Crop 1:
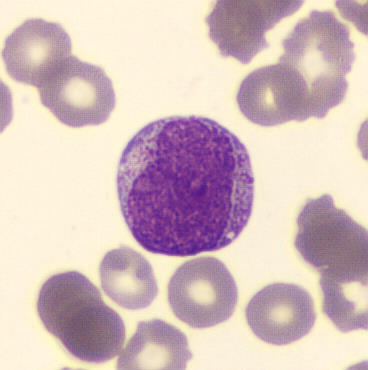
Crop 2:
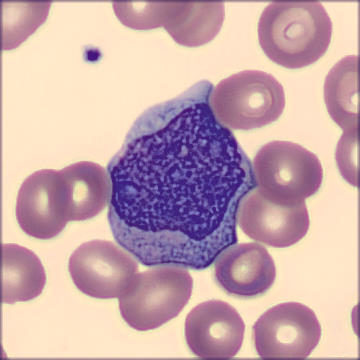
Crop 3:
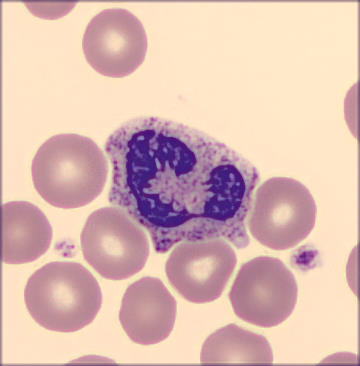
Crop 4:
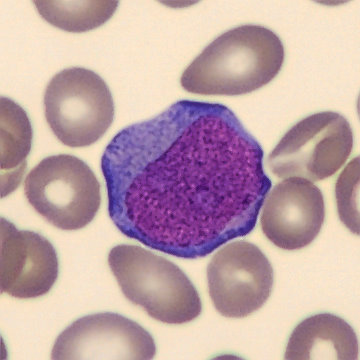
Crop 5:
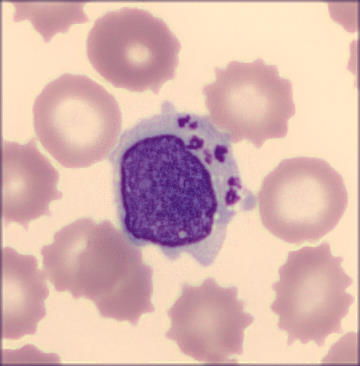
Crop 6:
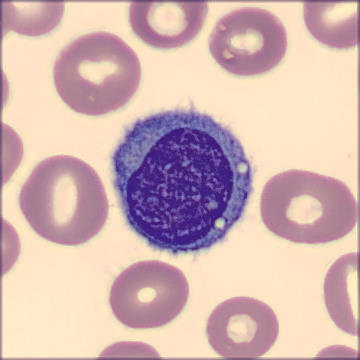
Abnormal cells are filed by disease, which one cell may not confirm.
Separate pictures from peripheral blood smears.
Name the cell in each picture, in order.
Crop 1: acute promyelocytic leukemia (AML-M3) cell
Crop 2: acute promyelocytic leukemia (AML-M3) cell
Crop 3: neutrophil
Crop 4: undifferentiated blast
Crop 5: large granular lymphocyte
Crop 6: mantle cell lymphoma cell